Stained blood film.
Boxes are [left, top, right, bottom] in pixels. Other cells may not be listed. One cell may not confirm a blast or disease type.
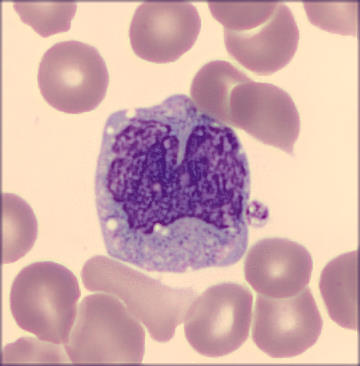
[91, 93, 254, 275]: monocyte